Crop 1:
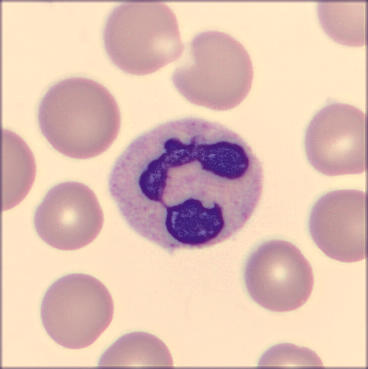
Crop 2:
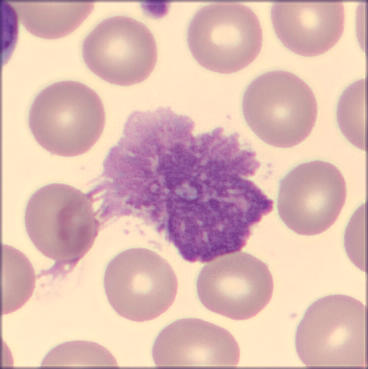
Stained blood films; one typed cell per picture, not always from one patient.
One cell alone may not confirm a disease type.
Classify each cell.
Crop 1: neutrophil
Crop 2: lysed cell